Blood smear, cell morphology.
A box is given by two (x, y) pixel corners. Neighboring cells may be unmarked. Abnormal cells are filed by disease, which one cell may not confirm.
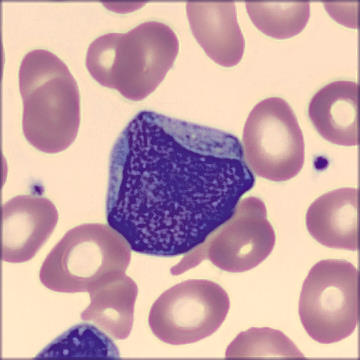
Undifferentiated blast: (101, 108)-(254, 269)